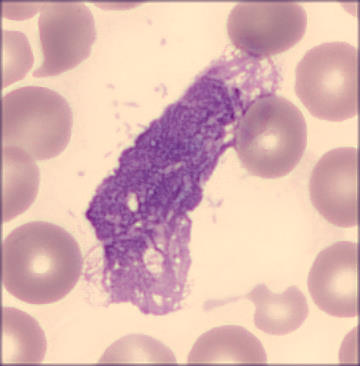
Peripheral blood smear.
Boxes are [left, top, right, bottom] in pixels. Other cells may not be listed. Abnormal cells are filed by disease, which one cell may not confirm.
Lysed cell: [86, 53, 255, 324]